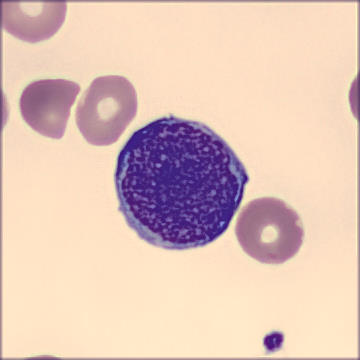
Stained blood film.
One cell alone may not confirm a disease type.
Cell type: undifferentiated blast.